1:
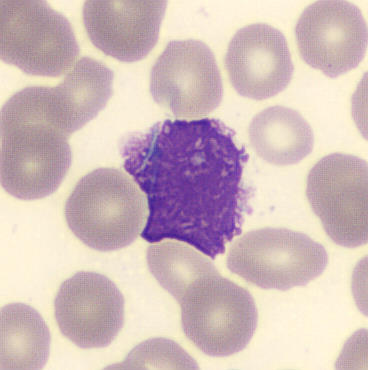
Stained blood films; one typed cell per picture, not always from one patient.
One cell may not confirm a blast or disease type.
Lysed cell.
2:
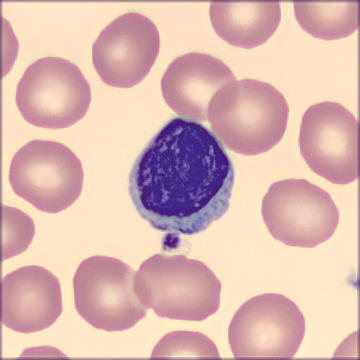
Chronic lymphocytic leukemia cell.
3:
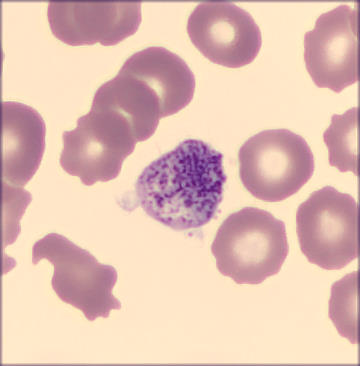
Giant platelet.
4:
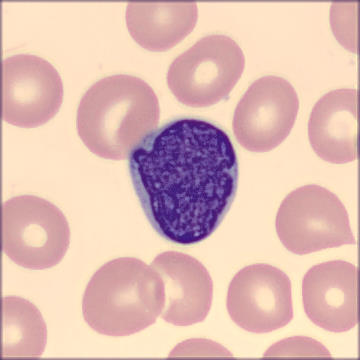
Undifferentiated blast.
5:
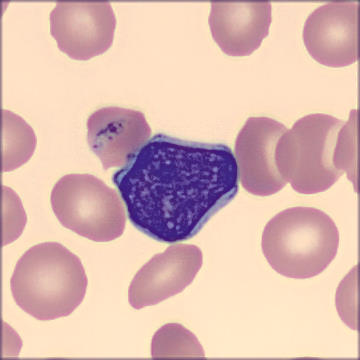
Chronic lymphocytic leukemia cell.
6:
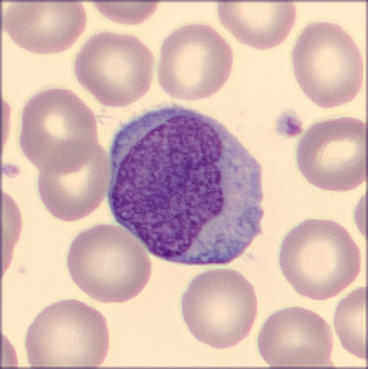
Monocyte.